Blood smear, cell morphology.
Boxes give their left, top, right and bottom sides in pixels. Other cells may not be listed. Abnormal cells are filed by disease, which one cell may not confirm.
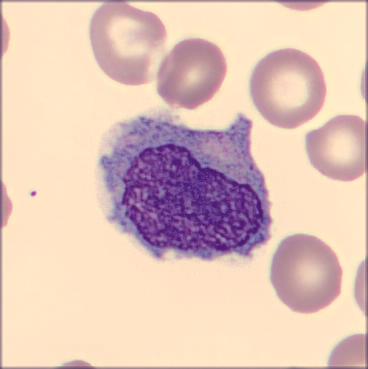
Monocyte: left=95, top=110, right=274, bottom=263